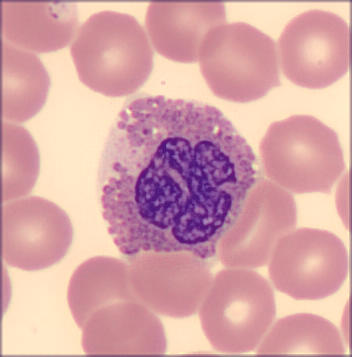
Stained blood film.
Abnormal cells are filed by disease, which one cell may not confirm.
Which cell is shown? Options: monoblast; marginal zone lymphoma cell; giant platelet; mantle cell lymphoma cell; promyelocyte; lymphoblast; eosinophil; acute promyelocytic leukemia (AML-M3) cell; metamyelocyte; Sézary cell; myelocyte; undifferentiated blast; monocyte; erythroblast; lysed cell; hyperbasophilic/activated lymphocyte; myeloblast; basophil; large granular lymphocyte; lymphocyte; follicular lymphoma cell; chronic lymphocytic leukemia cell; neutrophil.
The cell is an eosinophil.